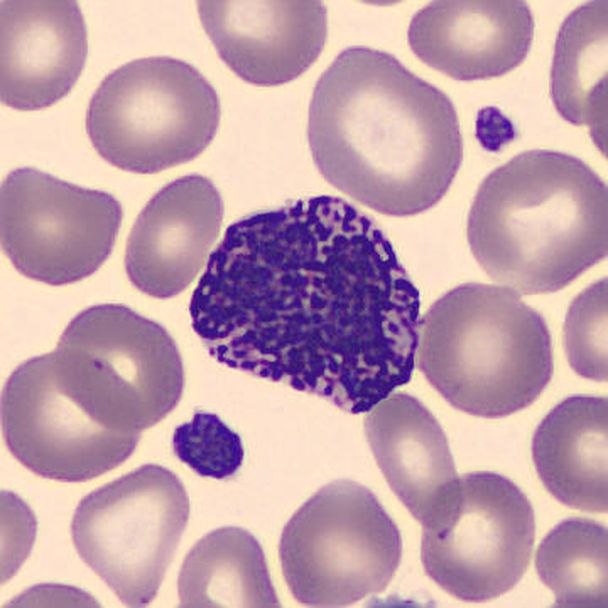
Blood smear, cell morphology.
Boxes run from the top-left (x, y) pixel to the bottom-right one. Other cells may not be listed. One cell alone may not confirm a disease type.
Basophil: (189, 191) to (423, 413)